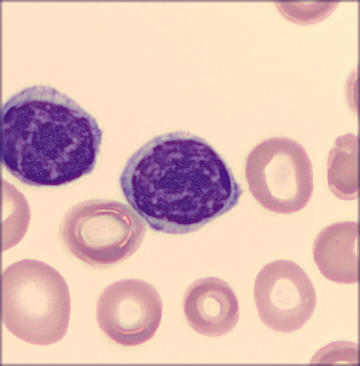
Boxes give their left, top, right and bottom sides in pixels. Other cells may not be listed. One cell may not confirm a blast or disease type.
Stained blood film.
Chronic lymphocytic leukemia cell: left=0, top=82, right=102, bottom=187
Chronic lymphocytic leukemia cell: left=121, top=128, right=239, bottom=237